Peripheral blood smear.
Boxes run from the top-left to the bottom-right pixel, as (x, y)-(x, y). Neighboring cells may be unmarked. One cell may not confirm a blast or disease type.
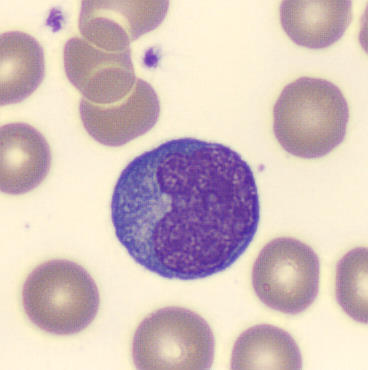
Hyperbasophilic/activated lymphocyte: (106, 134)-(265, 283)